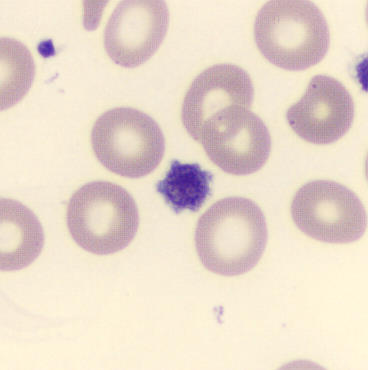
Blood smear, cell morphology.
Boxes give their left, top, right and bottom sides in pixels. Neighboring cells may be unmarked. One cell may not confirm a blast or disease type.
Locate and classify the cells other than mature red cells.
Giant platelet: left=151, top=145, right=228, bottom=217